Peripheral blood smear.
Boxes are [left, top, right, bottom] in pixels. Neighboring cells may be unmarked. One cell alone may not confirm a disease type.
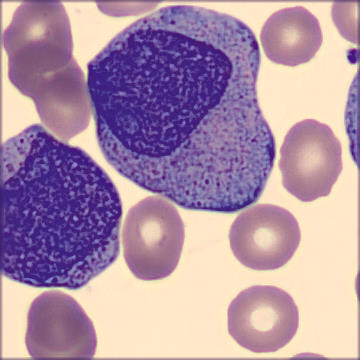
[88, 6, 274, 216]: acute promyelocytic leukemia (AML-M3) cell
[343, 48, 359, 196]: acute promyelocytic leukemia (AML-M3) cell